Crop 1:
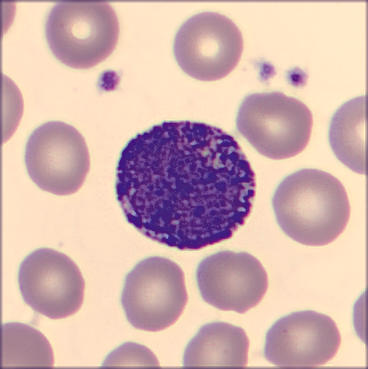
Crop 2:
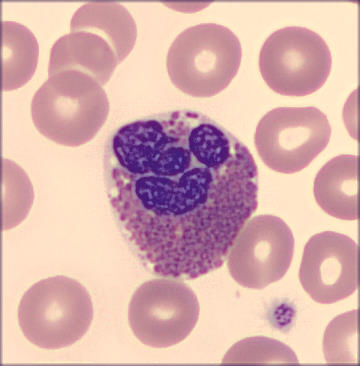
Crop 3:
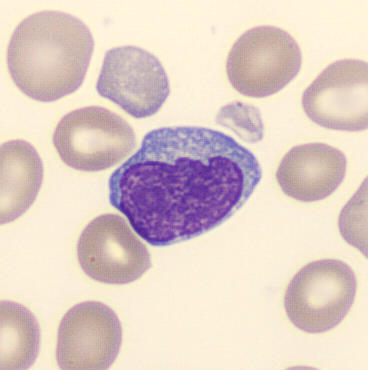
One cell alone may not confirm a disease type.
Stained blood films; one typed cell per picture, not always from one patient.
Crop 1: basophil
Crop 2: eosinophil
Crop 3: hyperbasophilic/activated lymphocyte